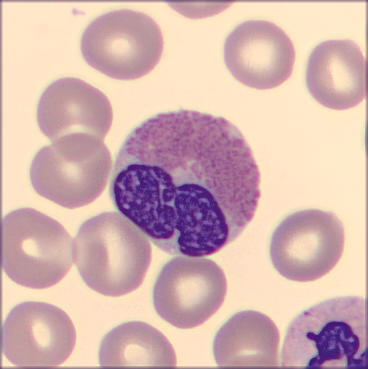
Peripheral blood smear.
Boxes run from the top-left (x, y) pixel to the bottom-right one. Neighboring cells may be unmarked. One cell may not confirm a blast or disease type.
(110, 105) to (262, 257): eosinophil
(278, 295) to (365, 368): eosinophil